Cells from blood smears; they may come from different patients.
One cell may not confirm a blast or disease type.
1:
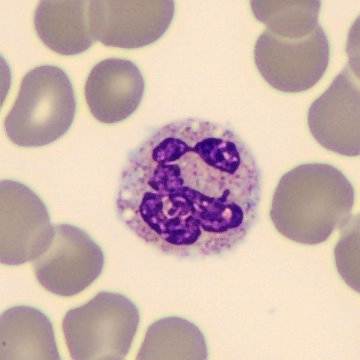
Neutrophil.
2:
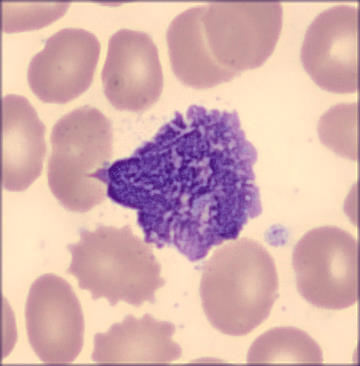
Lysed cell.
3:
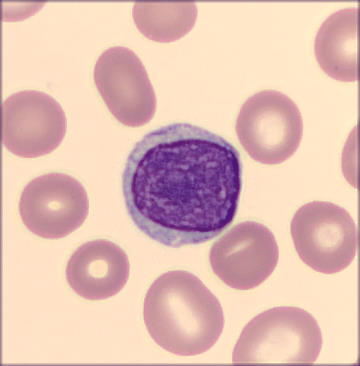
Chronic lymphocytic leukemia cell.